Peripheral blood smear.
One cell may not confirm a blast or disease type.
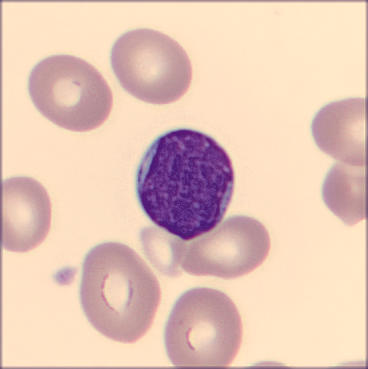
Classified as a lymphoblast.